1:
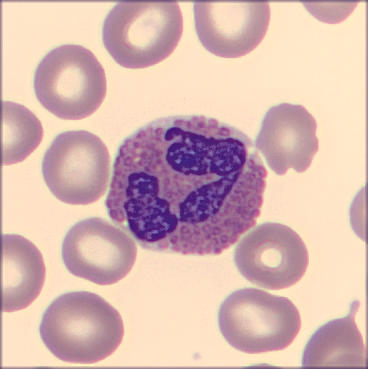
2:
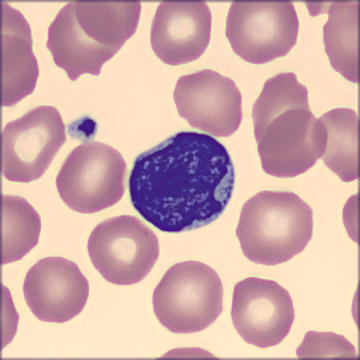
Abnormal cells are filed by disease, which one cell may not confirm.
Cells from blood smears; they may come from different patients.
1: eosinophil
2: chronic lymphocytic leukemia cell